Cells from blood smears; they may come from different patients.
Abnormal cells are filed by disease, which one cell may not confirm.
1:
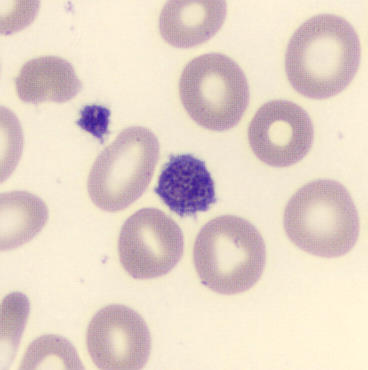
Giant platelet.
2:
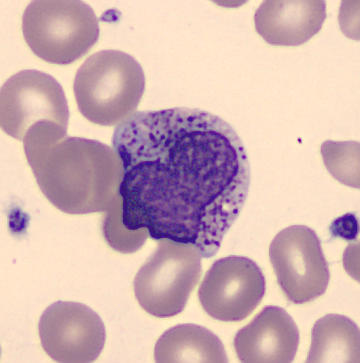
Metamyelocyte.
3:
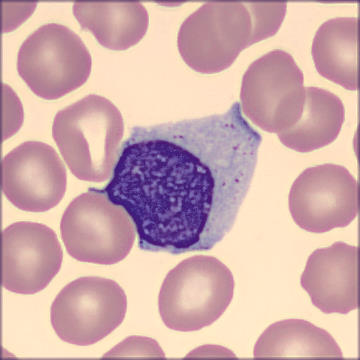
Large granular lymphocyte.
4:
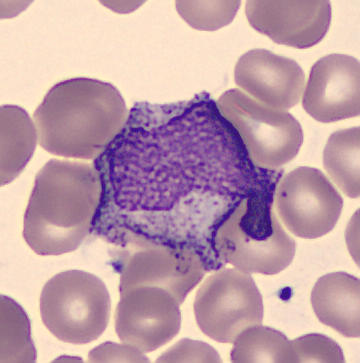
Myelocyte.